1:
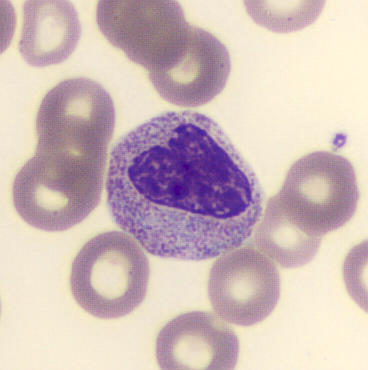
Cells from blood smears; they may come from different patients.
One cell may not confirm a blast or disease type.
Metamyelocyte.
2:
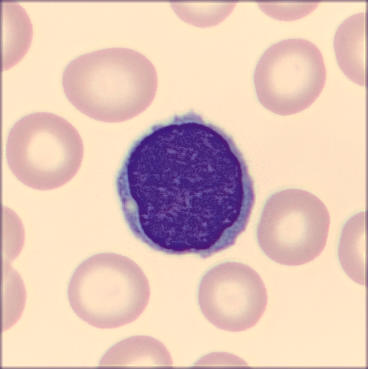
Sézary cell.
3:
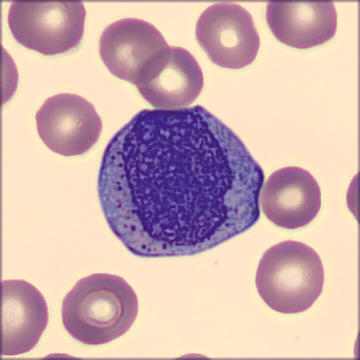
Acute promyelocytic leukemia (AML-M3) cell.